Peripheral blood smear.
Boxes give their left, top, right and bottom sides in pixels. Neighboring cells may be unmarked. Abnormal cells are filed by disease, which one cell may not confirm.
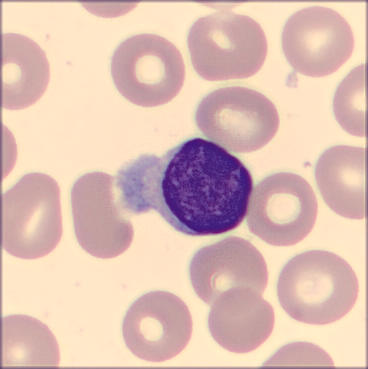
Chronic lymphocytic leukemia cell: left=122, top=135, right=255, bottom=238